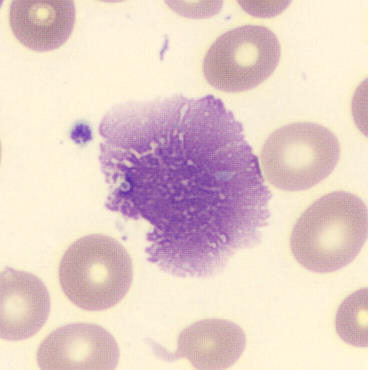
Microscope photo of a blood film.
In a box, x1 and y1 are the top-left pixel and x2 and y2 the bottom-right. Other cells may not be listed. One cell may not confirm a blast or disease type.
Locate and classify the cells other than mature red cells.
Lysed cell: x1=95 y1=92 x2=272 y2=279